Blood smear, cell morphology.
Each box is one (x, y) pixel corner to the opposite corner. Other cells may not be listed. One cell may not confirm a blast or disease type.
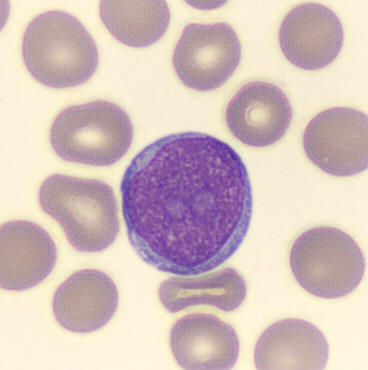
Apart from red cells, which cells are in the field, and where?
Undifferentiated blast: (118, 127) to (257, 277)